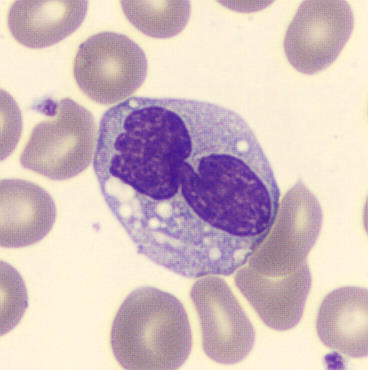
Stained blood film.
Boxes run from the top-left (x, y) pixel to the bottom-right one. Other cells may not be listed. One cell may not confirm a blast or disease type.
Monocyte: (91, 97) to (283, 280)